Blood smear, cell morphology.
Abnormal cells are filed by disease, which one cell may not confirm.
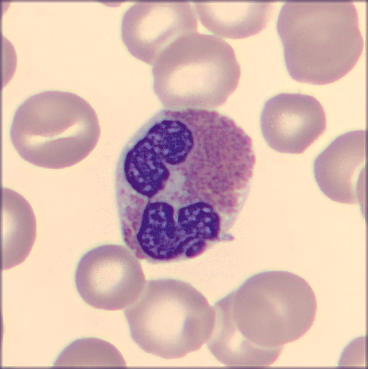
Classified as an eosinophil.